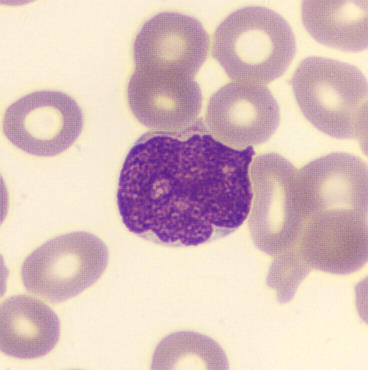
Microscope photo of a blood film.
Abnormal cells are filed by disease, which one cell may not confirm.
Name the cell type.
Myeloblast.